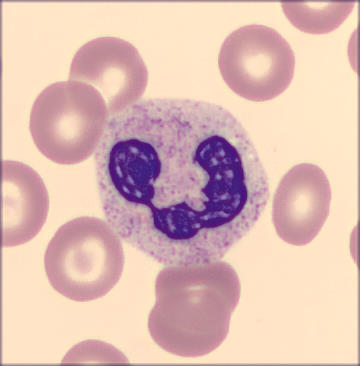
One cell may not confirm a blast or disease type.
Blood smear, cell morphology.
This is a neutrophil.